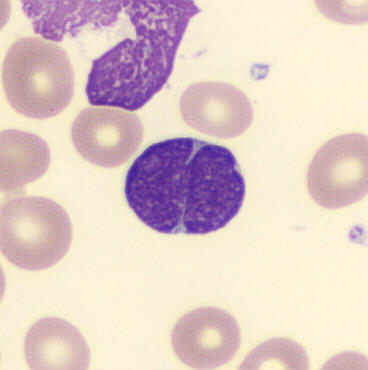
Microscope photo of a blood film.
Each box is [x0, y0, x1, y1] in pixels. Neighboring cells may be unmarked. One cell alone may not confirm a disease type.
Follicular lymphoma cell: [123, 134, 248, 238]